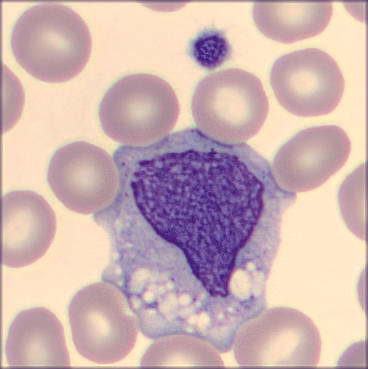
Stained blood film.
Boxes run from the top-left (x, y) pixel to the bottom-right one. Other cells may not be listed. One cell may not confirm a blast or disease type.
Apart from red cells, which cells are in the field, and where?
Monocyte: (96, 123) to (283, 349)